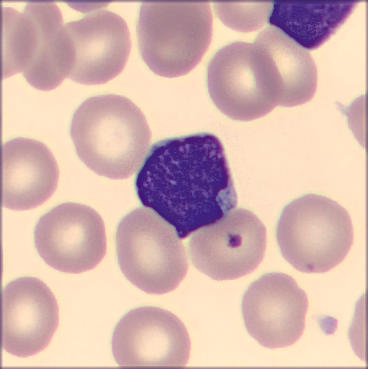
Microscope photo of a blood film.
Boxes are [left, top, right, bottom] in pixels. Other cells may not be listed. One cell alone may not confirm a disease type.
Chronic lymphocytic leukemia cell: [133, 129, 237, 239]